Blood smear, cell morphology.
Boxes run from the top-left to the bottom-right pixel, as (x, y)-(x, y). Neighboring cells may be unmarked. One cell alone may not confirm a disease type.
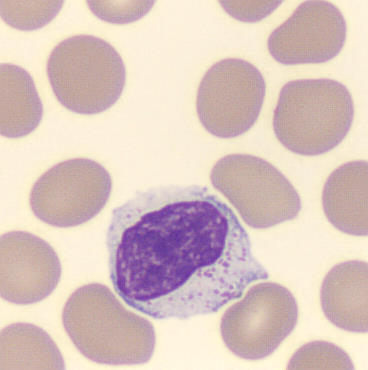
Large granular lymphocyte: (102, 177)-(264, 321)